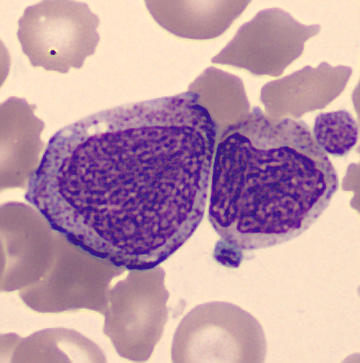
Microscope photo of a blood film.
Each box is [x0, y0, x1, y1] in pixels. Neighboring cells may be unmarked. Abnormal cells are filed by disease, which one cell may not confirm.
[29, 95, 213, 271]: promyelocyte